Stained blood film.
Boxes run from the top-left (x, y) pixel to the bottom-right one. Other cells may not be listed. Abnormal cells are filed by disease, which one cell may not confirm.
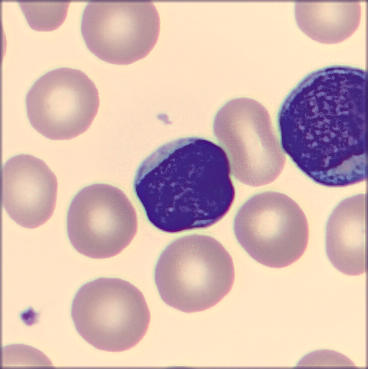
Chronic lymphocytic leukemia cell: (131, 135) to (233, 233)
Chronic lymphocytic leukemia cell: (275, 64) to (366, 187)